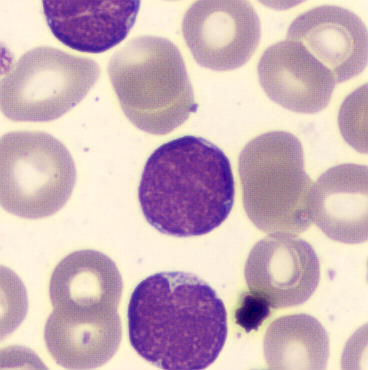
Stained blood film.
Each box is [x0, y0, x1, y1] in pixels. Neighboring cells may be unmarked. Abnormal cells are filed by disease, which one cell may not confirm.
[125, 267, 229, 370]: mantle cell lymphoma cell
[135, 135, 237, 240]: mantle cell lymphoma cell